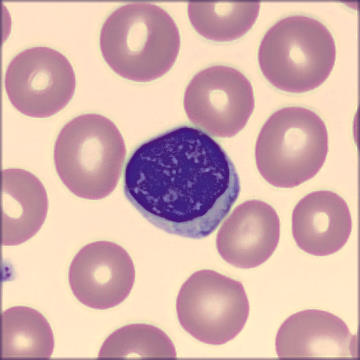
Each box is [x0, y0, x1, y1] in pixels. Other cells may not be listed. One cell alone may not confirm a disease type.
Microscope photo of a blood film.
[123, 123, 240, 240]: chronic lymphocytic leukemia cell